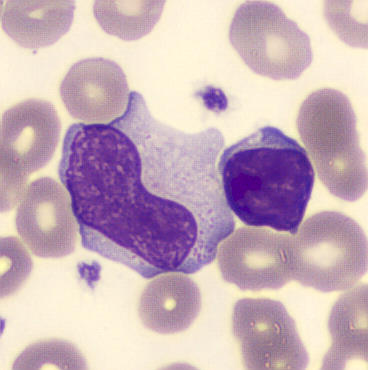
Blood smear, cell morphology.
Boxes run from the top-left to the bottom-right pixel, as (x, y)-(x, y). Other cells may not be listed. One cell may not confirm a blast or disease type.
Hyperbasophilic/activated lymphocyte: (57, 91)-(230, 279)
Lymphocyte: (212, 101)-(311, 224)